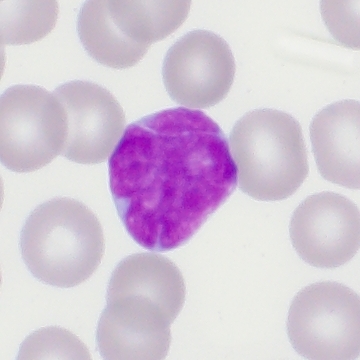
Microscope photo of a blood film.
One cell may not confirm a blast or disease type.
This is a follicular lymphoma cell.